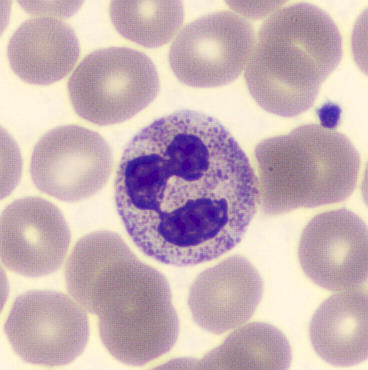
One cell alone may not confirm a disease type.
Stained blood film.
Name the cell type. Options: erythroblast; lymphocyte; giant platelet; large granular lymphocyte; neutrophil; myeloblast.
Neutrophil.